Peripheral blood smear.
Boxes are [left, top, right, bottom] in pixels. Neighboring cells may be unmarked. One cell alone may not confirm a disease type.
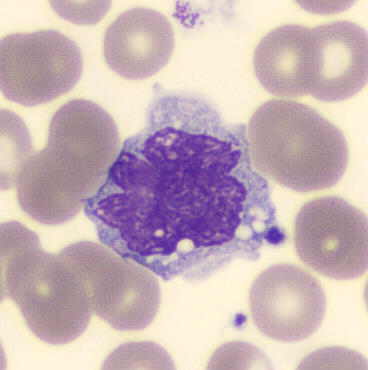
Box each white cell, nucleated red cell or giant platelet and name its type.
Monocyte: [83, 92, 277, 284]